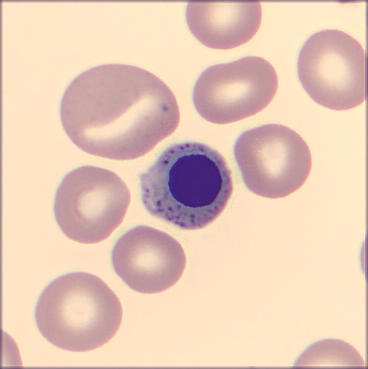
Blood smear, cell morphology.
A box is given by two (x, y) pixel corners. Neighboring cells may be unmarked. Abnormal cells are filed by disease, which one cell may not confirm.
(139, 138)-(235, 229): erythroblast